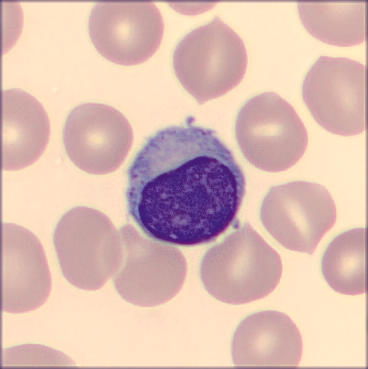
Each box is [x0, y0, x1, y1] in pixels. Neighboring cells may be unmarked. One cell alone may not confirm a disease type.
Blood smear, cell morphology.
[125, 123, 246, 247]: large granular lymphocyte